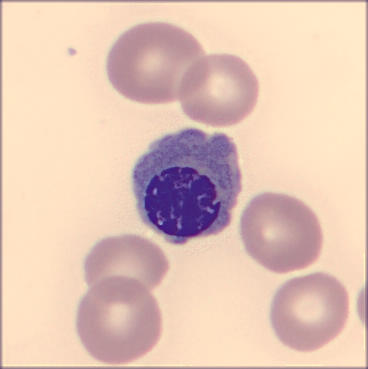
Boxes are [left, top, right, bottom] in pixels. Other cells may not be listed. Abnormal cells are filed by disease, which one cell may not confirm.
Stained blood film.
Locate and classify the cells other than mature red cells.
Erythroblast: [129, 125, 242, 245]